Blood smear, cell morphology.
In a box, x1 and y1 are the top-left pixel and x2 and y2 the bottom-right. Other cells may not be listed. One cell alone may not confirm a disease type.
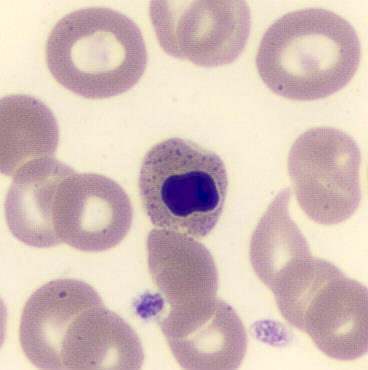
Erythroblast: x1=137 y1=137 x2=229 y2=238